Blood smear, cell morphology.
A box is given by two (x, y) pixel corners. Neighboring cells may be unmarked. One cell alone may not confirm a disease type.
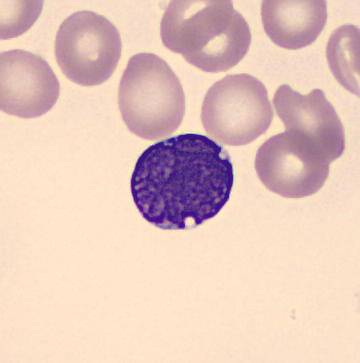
Lymphoblast: (127, 131)-(235, 232)